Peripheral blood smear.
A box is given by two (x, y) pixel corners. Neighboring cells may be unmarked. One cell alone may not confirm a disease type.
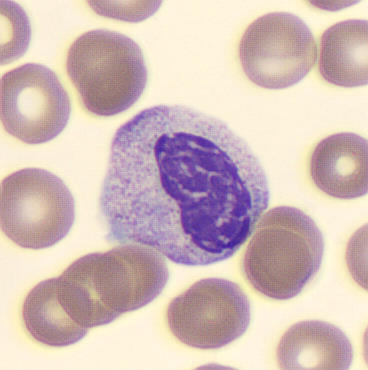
(95, 101)-(270, 269): metamyelocyte